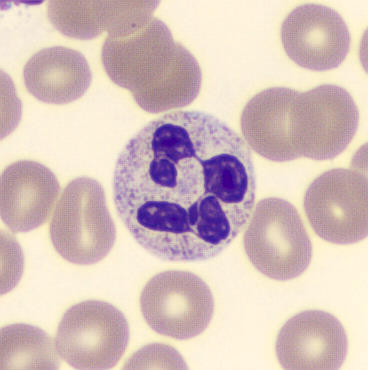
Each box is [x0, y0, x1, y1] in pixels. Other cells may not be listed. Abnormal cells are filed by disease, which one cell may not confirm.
Microscope photo of a blood film.
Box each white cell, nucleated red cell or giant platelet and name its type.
Neutrophil: [111, 106, 256, 262]